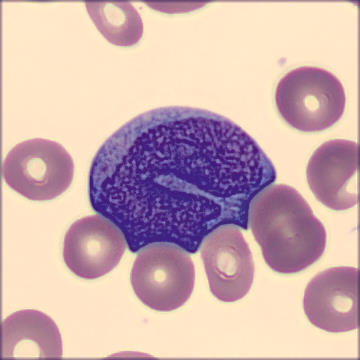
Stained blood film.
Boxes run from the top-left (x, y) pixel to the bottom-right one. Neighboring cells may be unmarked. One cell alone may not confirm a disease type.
(86, 101) to (278, 256): acute promyelocytic leukemia (AML-M3) cell